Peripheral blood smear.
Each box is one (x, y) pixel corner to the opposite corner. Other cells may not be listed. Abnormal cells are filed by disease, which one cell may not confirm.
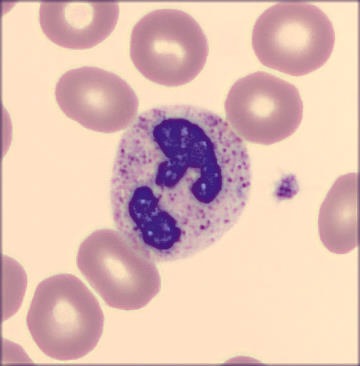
(108, 101) to (251, 262): neutrophil